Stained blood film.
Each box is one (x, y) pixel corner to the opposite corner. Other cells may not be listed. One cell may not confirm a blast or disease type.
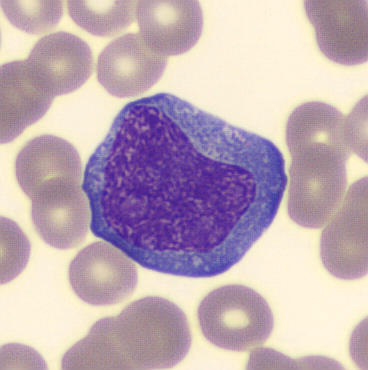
Hyperbasophilic/activated lymphocyte: (81, 87) to (290, 282)